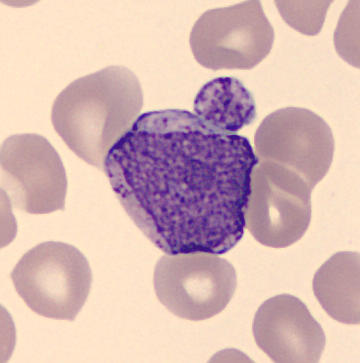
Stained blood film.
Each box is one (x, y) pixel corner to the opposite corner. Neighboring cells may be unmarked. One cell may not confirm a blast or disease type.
Promyelocyte: (102, 73) to (255, 223)